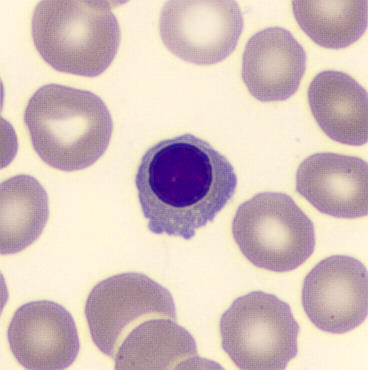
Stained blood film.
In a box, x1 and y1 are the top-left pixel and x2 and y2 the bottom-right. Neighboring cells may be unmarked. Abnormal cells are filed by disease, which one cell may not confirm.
Erythroblast: x1=133 y1=130 x2=238 y2=240